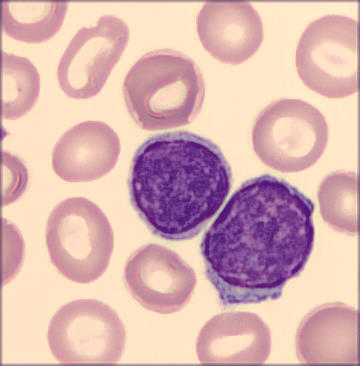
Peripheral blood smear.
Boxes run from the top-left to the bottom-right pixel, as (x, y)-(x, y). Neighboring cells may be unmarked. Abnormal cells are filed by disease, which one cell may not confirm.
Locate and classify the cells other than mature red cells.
Chronic lymphocytic leukemia cell: (127, 131)-(232, 241)
Chronic lymphocytic leukemia cell: (200, 175)-(316, 305)